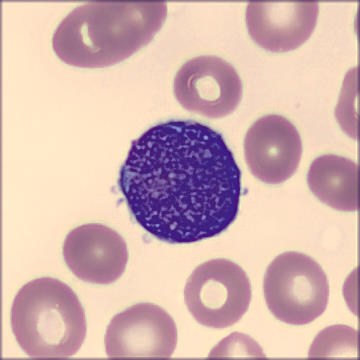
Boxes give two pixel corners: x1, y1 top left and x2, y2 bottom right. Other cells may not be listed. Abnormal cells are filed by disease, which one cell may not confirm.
Peripheral blood smear.
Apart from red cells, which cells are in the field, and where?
Undifferentiated blast: x1=116 y1=117 x2=243 y2=246